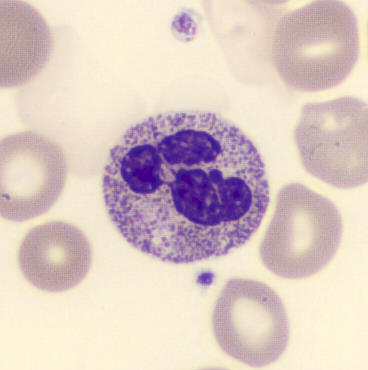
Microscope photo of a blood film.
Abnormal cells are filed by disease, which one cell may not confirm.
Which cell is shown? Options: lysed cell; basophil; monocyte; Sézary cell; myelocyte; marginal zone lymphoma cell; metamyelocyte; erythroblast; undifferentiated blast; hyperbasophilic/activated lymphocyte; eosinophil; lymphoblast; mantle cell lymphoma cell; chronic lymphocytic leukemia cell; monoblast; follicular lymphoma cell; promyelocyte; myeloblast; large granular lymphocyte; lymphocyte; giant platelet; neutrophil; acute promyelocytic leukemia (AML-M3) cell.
The cell is a neutrophil.